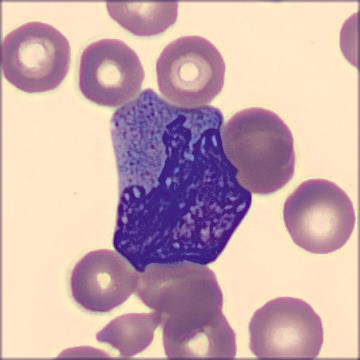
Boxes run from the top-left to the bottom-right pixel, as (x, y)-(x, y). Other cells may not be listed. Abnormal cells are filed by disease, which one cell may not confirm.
Peripheral blood smear.
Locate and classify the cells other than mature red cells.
Acute promyelocytic leukemia (AML-M3) cell: (108, 88)-(251, 277)